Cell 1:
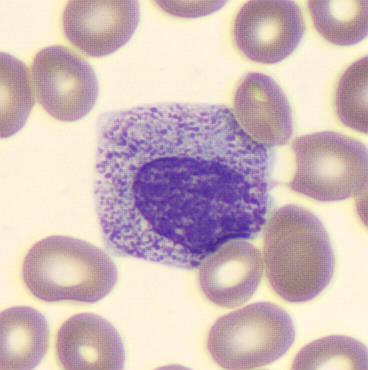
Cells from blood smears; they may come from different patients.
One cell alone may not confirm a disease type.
Myelocyte.
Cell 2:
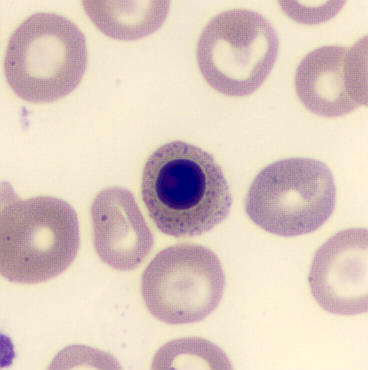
Erythroblast.